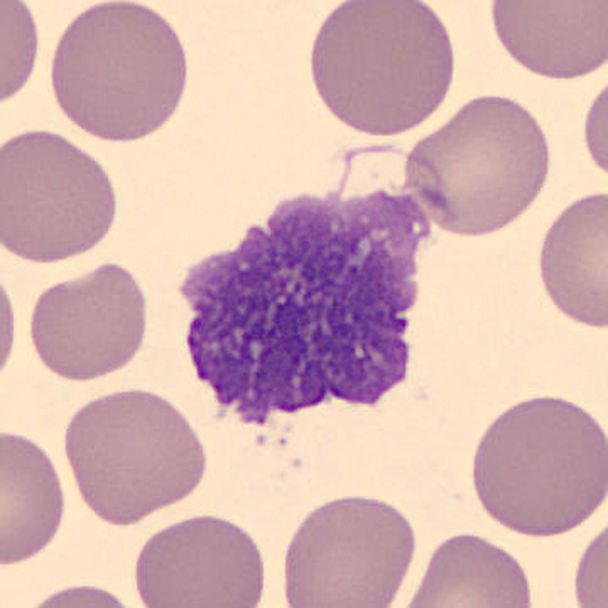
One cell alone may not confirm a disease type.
Stained blood film.
Classified as a lysed cell.